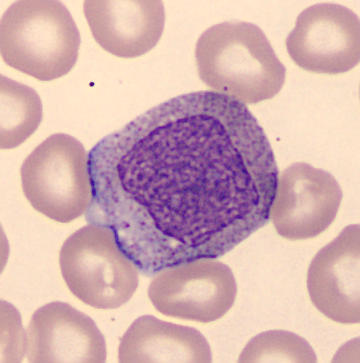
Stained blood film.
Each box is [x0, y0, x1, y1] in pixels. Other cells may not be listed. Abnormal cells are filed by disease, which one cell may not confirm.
Promyelocyte: [84, 86, 281, 277]